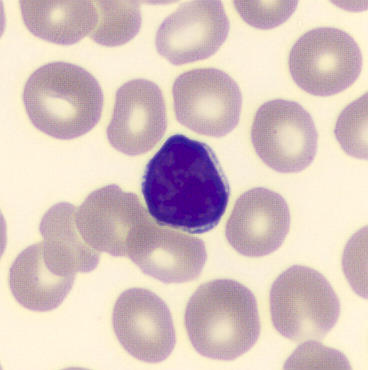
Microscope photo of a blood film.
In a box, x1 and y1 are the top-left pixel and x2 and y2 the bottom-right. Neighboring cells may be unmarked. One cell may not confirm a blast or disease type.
x1=141 y1=133 x2=231 y2=233: chronic lymphocytic leukemia cell